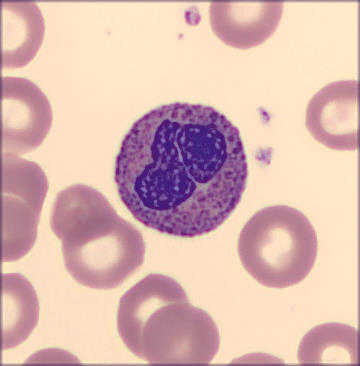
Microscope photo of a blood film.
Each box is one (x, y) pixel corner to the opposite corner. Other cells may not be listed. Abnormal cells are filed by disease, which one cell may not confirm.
Eosinophil: (111, 99) to (249, 240)